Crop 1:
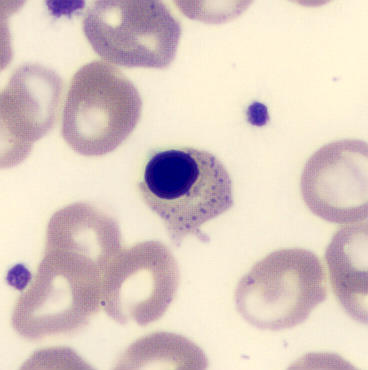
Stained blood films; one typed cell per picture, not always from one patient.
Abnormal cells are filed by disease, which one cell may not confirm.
Erythroblast.
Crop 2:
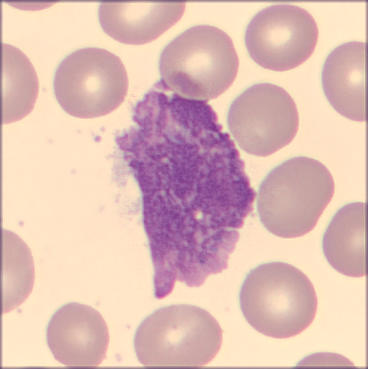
Lysed cell.